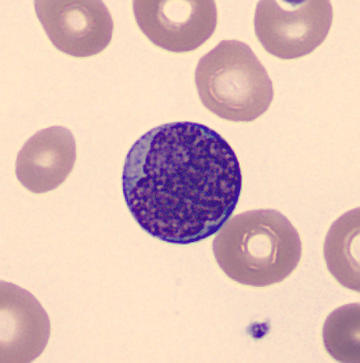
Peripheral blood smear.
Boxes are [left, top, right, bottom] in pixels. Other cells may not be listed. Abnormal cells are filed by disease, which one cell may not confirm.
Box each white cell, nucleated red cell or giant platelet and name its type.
Monoblast: [119, 119, 244, 245]